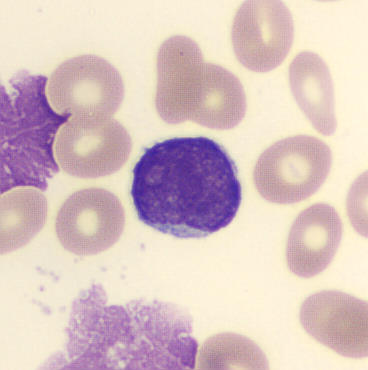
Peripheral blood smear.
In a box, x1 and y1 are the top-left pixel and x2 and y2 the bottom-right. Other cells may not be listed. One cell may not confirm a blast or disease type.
x1=4 y1=51 x2=86 y2=188: lysed cell
x1=45 y1=267 x2=195 y2=370: lysed cell
x1=128 y1=133 x2=243 y2=242: mantle cell lymphoma cell
3 cells are marked: lysed cell (2) and mantle cell lymphoma cell (1).